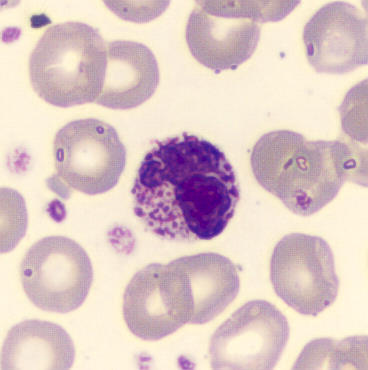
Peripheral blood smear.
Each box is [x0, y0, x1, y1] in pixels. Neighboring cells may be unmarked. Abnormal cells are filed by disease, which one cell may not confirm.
Basophil: [128, 128, 241, 245]